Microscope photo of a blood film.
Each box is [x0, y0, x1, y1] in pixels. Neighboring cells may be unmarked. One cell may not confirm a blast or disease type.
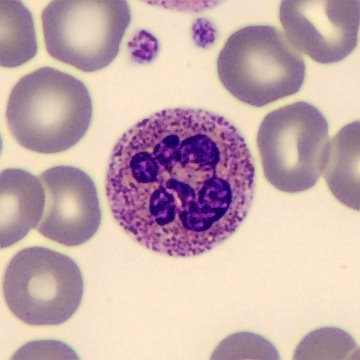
Neutrophil: [102, 104, 258, 259]